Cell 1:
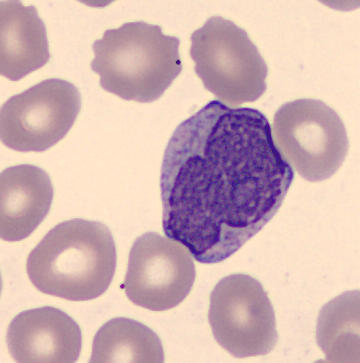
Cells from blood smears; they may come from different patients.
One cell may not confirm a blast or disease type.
Acute promyelocytic leukemia (AML-M3) cell.
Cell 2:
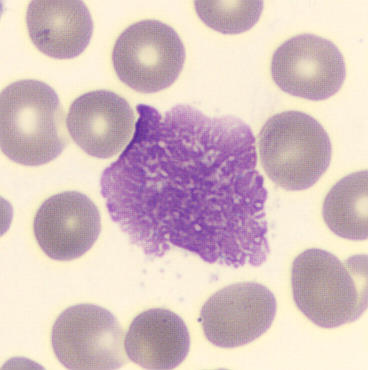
Lysed cell.
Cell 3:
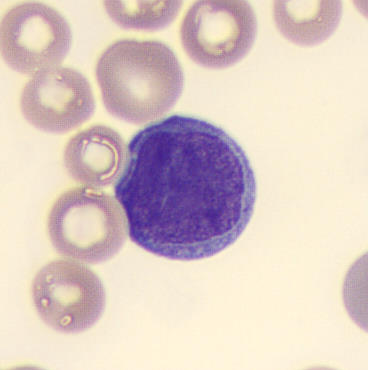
Acute promyelocytic leukemia (AML-M3) cell.